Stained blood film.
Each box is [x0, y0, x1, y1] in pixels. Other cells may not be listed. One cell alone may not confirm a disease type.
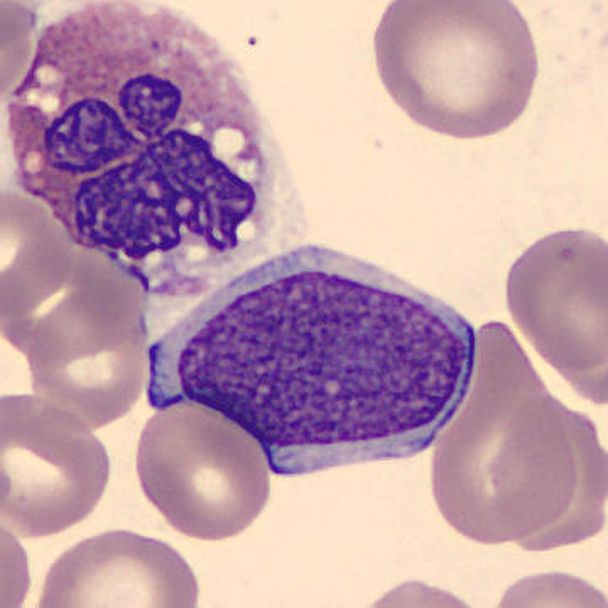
[9, 3, 287, 298]: eosinophil
[148, 239, 480, 479]: myeloblast